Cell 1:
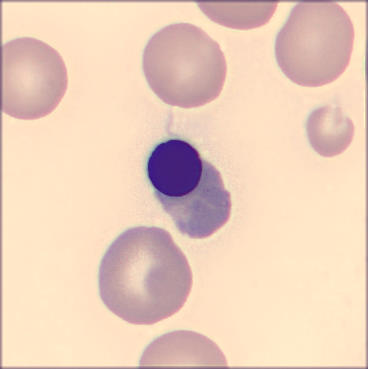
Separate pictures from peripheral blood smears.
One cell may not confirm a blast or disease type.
Erythroblast.
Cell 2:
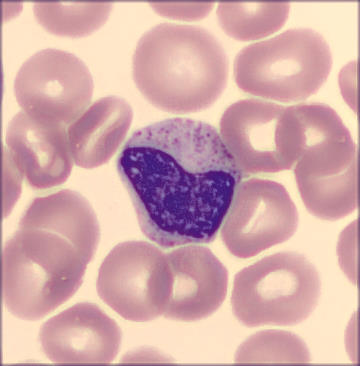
Metamyelocyte.
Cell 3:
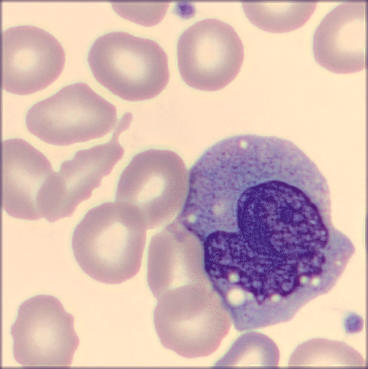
Monocyte.
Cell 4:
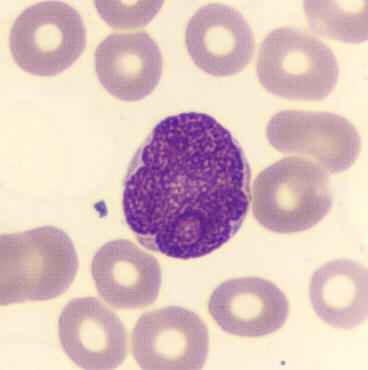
Myeloblast.